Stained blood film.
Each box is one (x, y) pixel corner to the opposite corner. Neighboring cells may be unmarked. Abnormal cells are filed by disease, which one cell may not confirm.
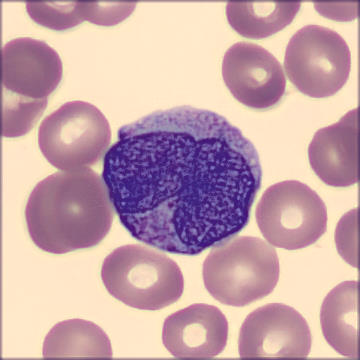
Acute promyelocytic leukemia (AML-M3) cell: (102, 103) to (264, 255)